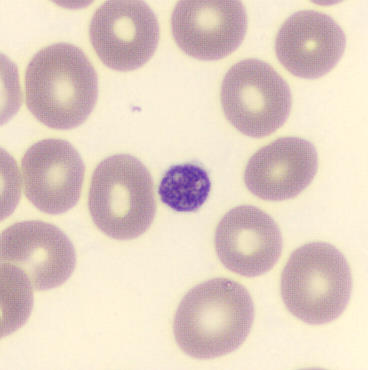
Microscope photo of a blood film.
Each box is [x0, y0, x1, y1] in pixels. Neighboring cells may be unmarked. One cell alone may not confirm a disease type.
Giant platelet: [144, 164, 214, 215]